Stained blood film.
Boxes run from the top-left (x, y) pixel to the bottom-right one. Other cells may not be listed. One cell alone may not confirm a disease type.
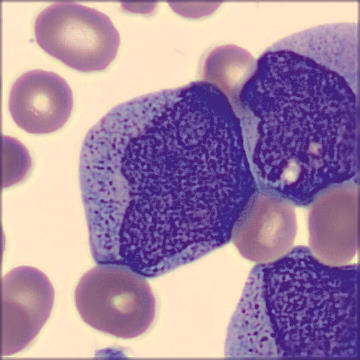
3 cells are marked: acute promyelocytic leukemia (AML-M3) cell (3).
Acute promyelocytic leukemia (AML-M3) cell: (78, 81) to (256, 280)
Acute promyelocytic leukemia (AML-M3) cell: (215, 244) to (345, 360)
Acute promyelocytic leukemia (AML-M3) cell: (232, 17) to (355, 183)